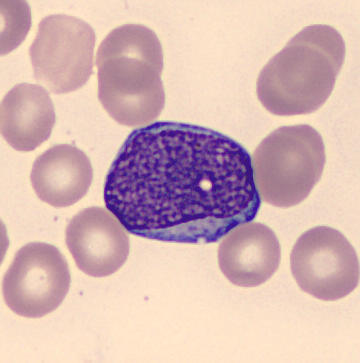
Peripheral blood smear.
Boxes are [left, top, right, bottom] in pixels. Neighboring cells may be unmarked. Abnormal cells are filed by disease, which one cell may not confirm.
Lymphoblast: [100, 118, 262, 247]